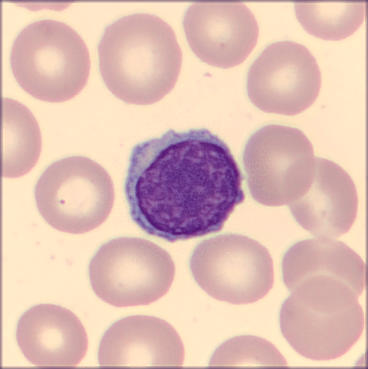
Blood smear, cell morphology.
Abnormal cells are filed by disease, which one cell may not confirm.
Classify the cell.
Lymphocyte.